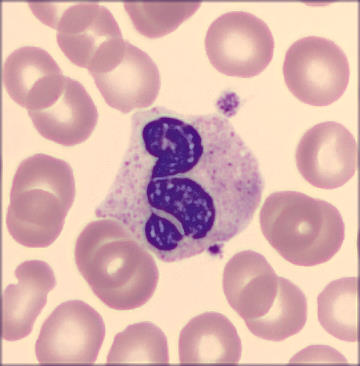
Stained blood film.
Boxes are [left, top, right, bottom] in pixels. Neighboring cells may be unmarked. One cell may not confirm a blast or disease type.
[97, 105, 263, 263]: neutrophil